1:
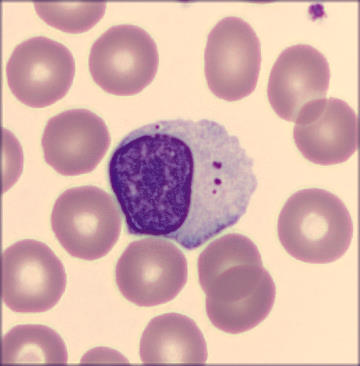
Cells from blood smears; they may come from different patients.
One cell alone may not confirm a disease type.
Large granular lymphocyte.
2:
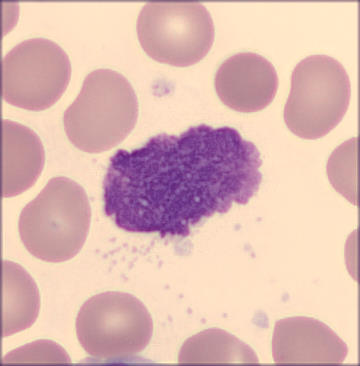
Lysed cell.